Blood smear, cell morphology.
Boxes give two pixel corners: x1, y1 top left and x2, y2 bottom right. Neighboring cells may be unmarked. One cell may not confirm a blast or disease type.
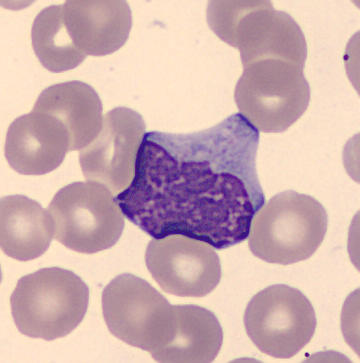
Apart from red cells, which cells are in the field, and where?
Hyperbasophilic/activated lymphocyte: x1=113 y1=114 x2=266 y2=253